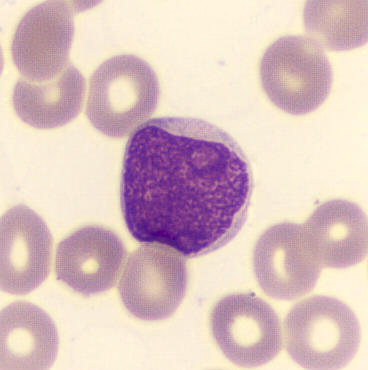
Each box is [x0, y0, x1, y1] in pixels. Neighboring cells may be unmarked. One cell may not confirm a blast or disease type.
Peripheral blood smear.
Myeloblast: [116, 115, 256, 261]